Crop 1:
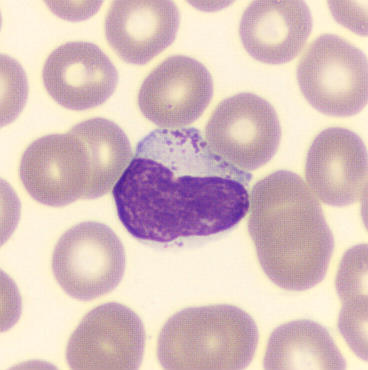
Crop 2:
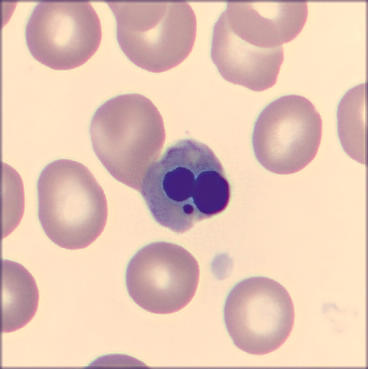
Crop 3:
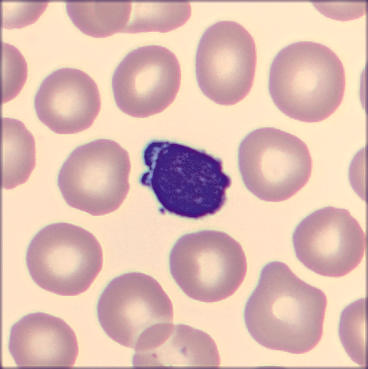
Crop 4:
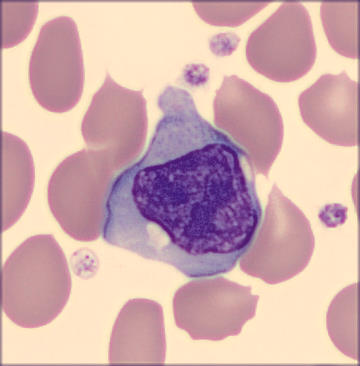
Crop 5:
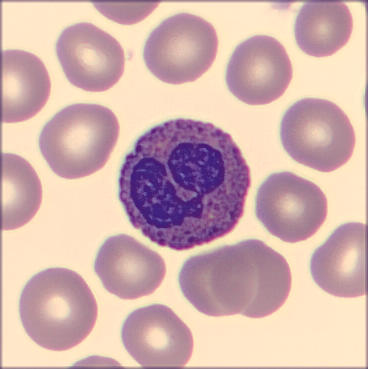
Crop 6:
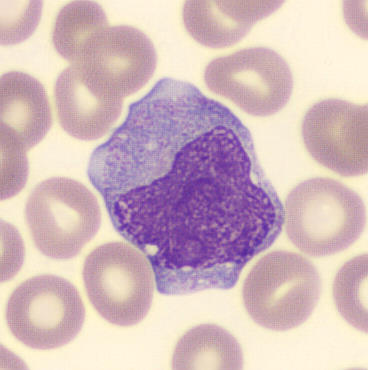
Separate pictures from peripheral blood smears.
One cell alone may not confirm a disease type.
Crop 1: large granular lymphocyte
Crop 2: erythroblast
Crop 3: lymphocyte
Crop 4: hyperbasophilic/activated lymphocyte
Crop 5: eosinophil
Crop 6: monocyte